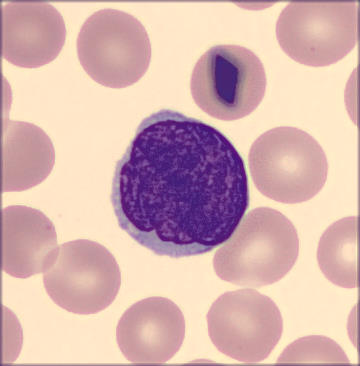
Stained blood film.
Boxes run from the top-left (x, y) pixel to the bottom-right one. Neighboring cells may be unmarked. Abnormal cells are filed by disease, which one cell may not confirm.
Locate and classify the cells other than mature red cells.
Sézary cell: (109, 108) to (248, 259)